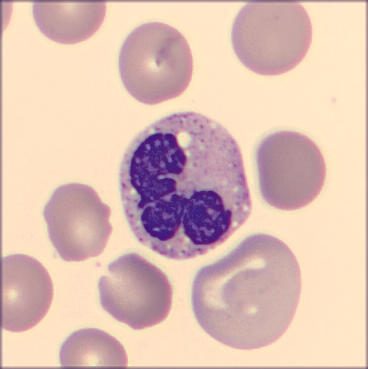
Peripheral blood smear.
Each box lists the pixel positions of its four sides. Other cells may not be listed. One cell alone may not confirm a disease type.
Neutrophil: left=116, top=110, right=253, bottom=262